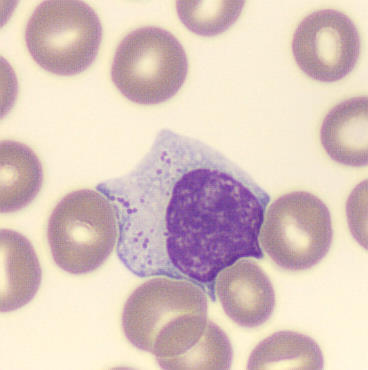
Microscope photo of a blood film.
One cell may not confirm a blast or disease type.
Large granular lymphocyte.